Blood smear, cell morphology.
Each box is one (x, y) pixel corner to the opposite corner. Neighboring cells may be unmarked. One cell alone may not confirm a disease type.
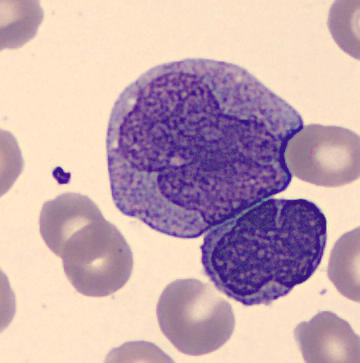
Acute promyelocytic leukemia (AML-M3) cell: (98, 55) to (291, 240)
Lymphocyte: (198, 181) to (319, 278)